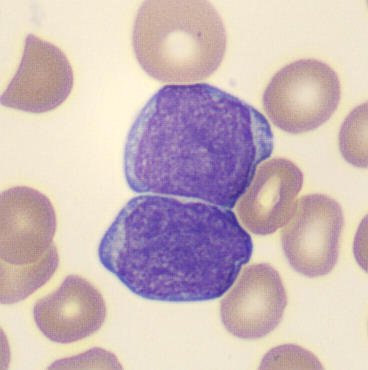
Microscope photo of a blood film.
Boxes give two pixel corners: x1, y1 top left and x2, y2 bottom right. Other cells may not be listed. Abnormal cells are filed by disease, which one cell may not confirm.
Undifferentiated blast: x1=95 y1=189 x2=254 y2=306
Undifferentiated blast: x1=119 y1=78 x2=271 y2=210